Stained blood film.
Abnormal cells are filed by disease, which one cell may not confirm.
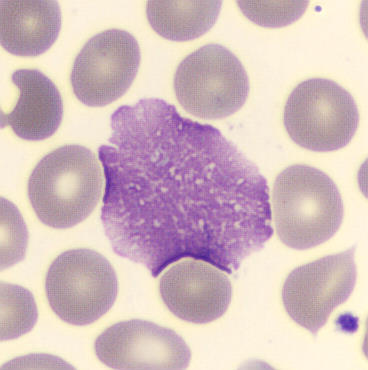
Lysed cell.